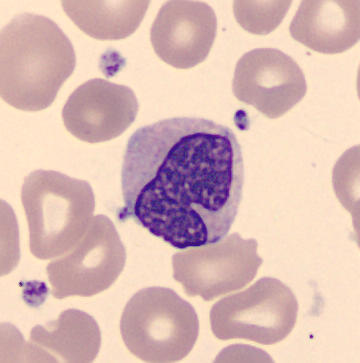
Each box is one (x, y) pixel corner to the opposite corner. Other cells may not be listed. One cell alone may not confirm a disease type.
Microscope photo of a blood film.
Metamyelocyte: (119, 114) to (246, 250)